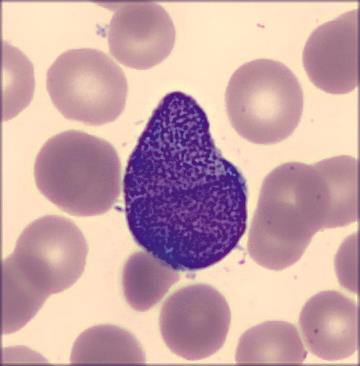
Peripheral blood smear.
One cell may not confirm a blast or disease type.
The cell is an acute promyelocytic leukemia (AML-M3) cell.